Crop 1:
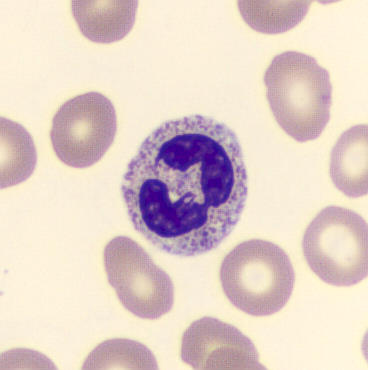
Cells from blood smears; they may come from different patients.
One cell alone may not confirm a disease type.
Neutrophil.
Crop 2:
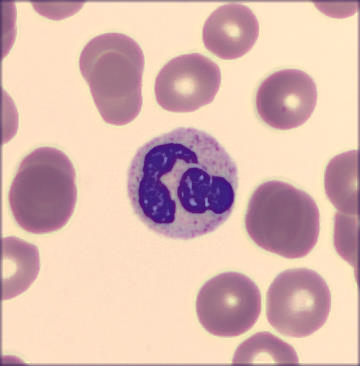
Neutrophil.
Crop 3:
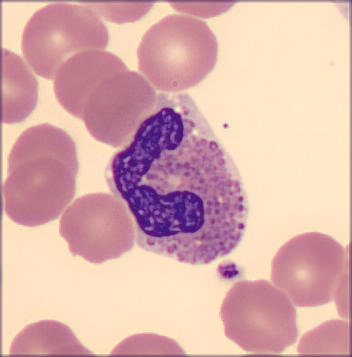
Eosinophil.